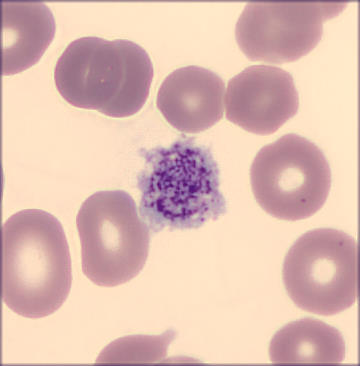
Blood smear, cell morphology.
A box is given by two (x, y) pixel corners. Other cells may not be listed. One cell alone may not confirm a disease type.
Giant platelet: (135, 137)-(225, 234)